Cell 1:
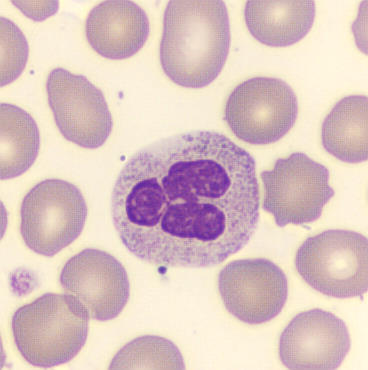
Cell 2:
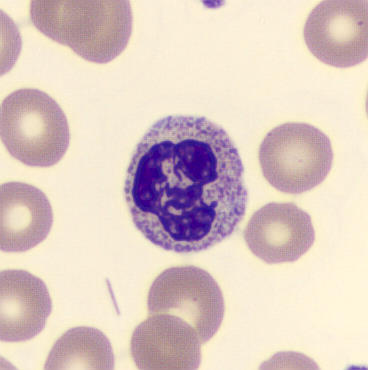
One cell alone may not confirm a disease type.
Cells from blood smears; they may come from different patients.
Cell 1: neutrophil
Cell 2: neutrophil